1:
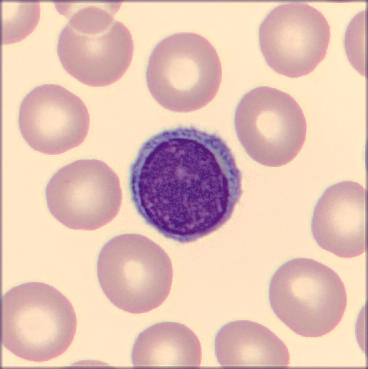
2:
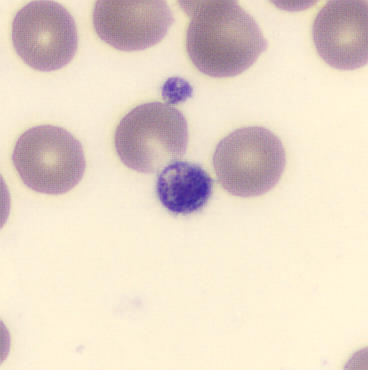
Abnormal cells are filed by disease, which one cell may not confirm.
Separate pictures from peripheral blood smears.
1: lymphocyte
2: giant platelet